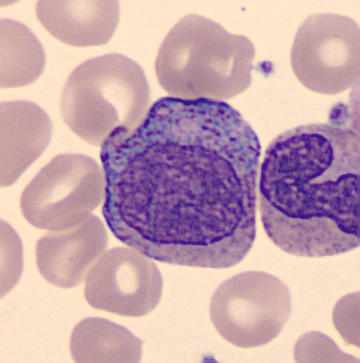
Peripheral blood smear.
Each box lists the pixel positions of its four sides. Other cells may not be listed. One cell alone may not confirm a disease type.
left=99, top=96, right=262, bottom=269: promyelocyte